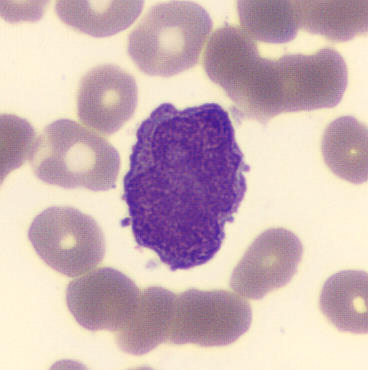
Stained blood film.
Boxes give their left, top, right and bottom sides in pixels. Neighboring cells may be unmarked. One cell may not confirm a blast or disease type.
Acute promyelocytic leukemia (AML-M3) cell: left=121, top=102, right=250, bottom=269